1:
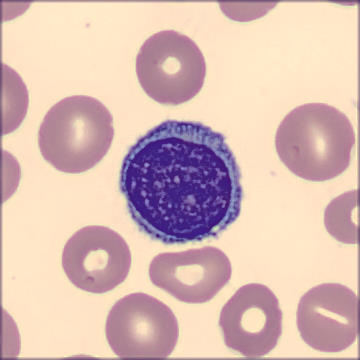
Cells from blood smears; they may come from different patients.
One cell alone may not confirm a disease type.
Mantle cell lymphoma cell.
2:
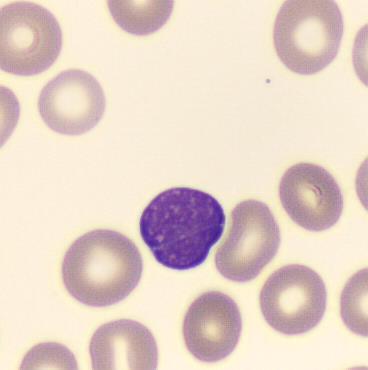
Follicular lymphoma cell.